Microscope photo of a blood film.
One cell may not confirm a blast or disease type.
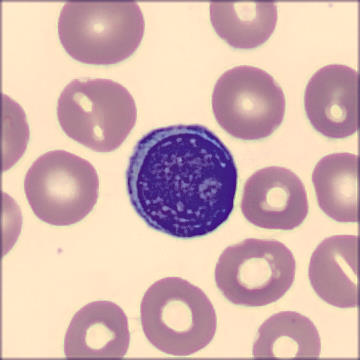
Lymphocyte.